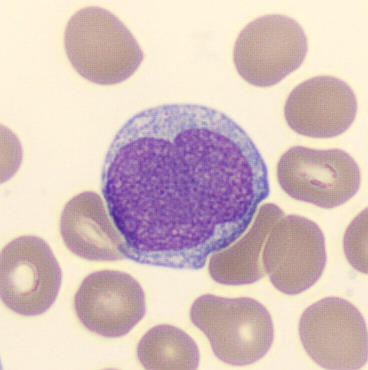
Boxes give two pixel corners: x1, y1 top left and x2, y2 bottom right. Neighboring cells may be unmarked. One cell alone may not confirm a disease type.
Microscope photo of a blood film.
Monoblast: x1=96 y1=99 x2=269 y2=272